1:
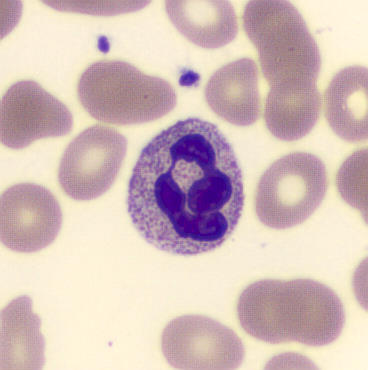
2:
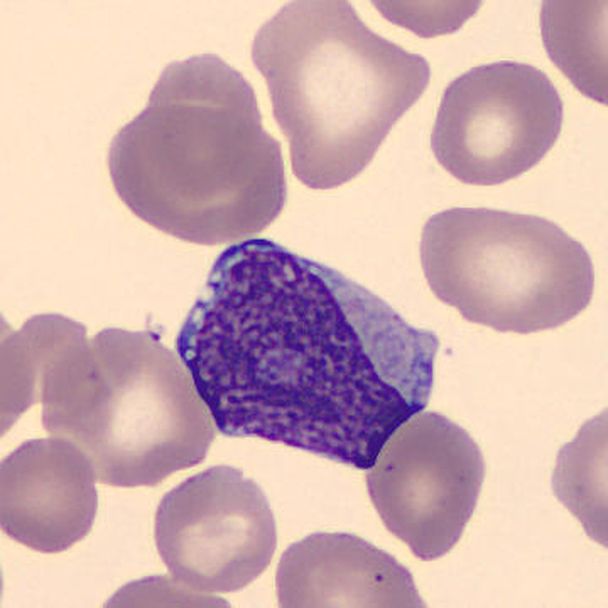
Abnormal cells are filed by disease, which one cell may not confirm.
Stained blood films; one typed cell per picture, not always from one patient.
1: neutrophil
2: myeloblast